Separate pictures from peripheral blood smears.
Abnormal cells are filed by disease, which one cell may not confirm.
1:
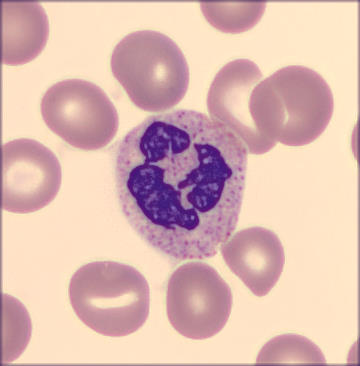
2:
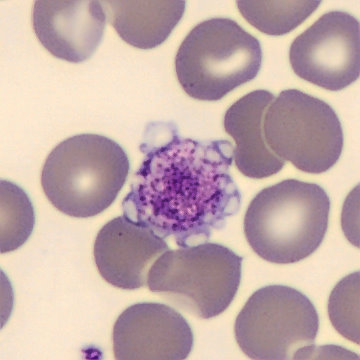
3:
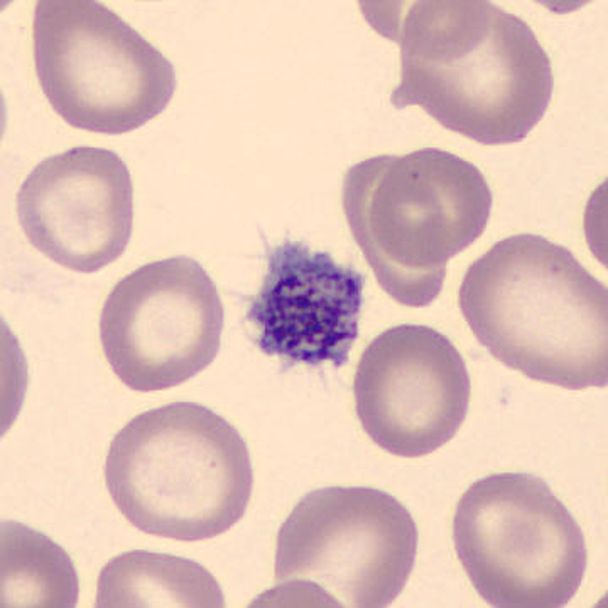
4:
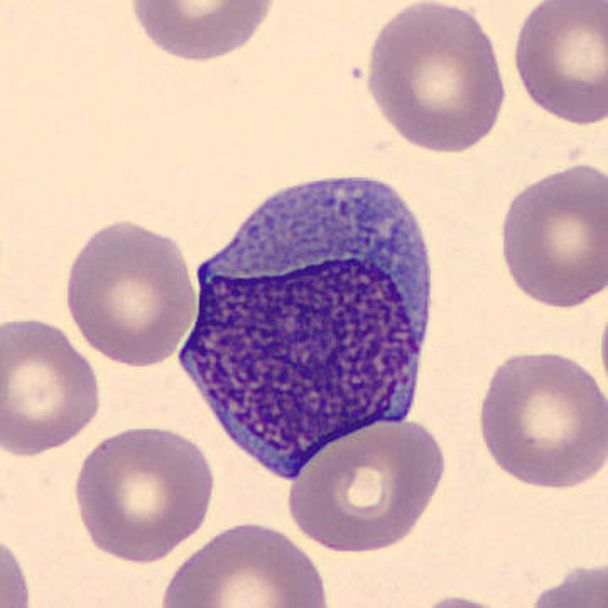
1: neutrophil
2: giant platelet
3: giant platelet
4: myeloblast